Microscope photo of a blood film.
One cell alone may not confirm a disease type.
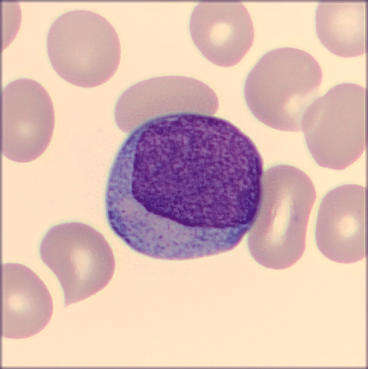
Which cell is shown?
Myeloblast.